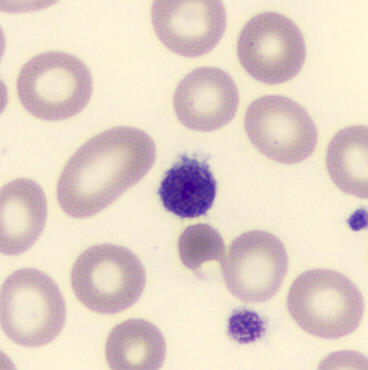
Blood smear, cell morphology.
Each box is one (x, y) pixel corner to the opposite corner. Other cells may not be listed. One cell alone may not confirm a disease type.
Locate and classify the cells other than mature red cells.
Giant platelet: (156, 155) to (218, 219)